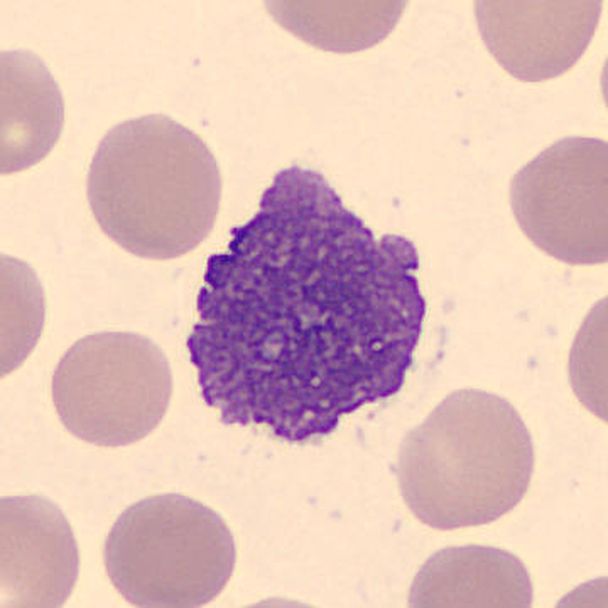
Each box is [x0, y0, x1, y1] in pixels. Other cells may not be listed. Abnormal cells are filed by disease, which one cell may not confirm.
Stained blood film.
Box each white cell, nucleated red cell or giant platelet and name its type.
Lysed cell: [187, 168, 428, 445]